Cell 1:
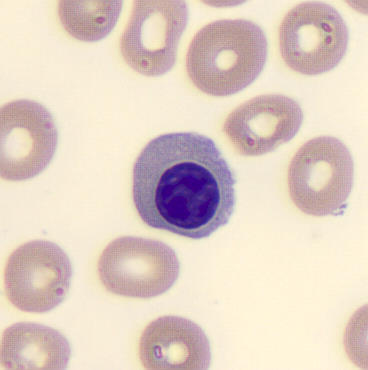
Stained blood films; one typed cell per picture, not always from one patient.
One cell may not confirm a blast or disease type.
Erythroblast.
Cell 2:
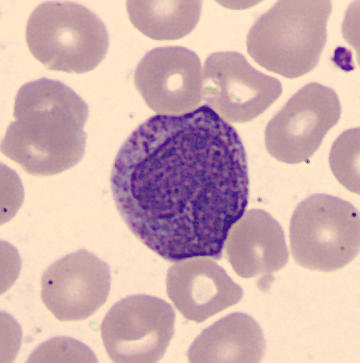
Myelocyte.
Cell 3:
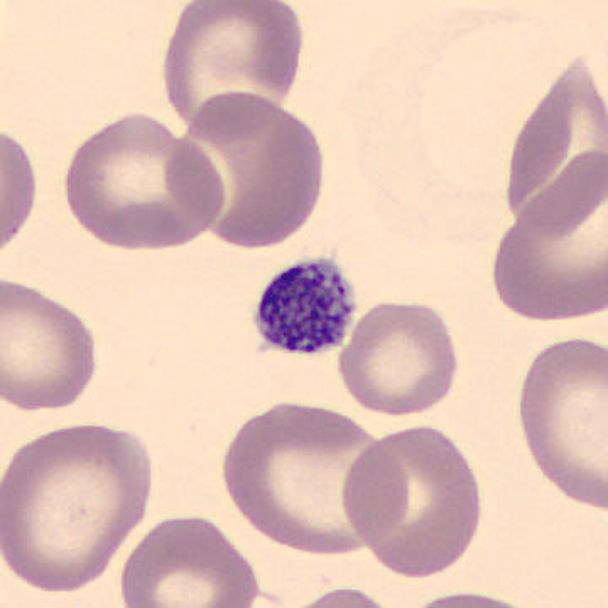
Giant platelet.
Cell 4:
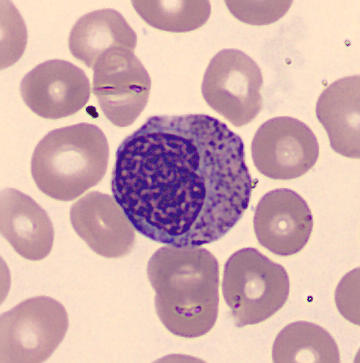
Myelocyte.
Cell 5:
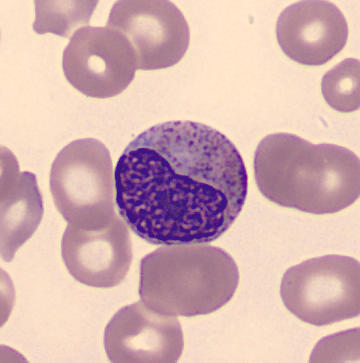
Metamyelocyte.
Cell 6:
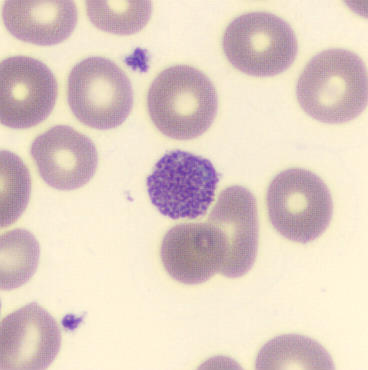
Giant platelet.